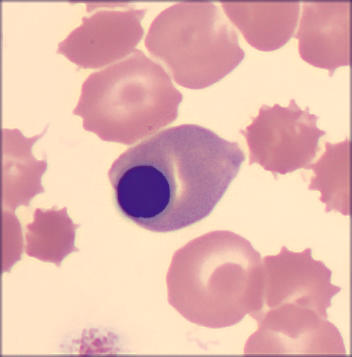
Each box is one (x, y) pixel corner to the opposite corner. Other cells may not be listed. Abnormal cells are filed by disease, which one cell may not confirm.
Microscope photo of a blood film.
(110, 124) to (244, 233): erythroblast